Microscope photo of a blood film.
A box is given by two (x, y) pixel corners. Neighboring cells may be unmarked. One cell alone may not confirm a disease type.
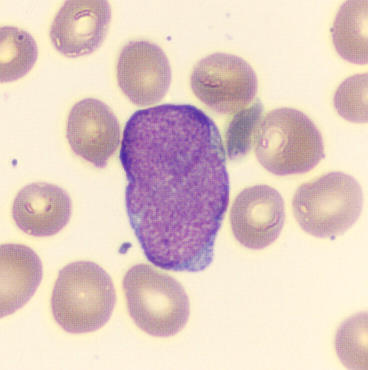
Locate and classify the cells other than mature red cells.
Acute promyelocytic leukemia (AML-M3) cell: (117, 100)-(233, 274)